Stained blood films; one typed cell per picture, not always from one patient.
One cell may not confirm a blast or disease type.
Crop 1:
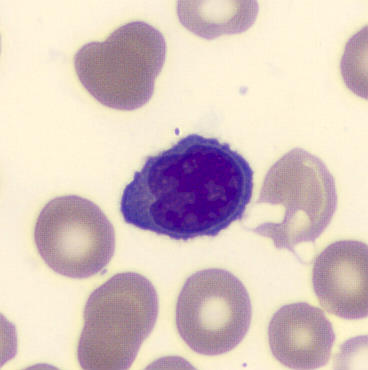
Lymphocyte.
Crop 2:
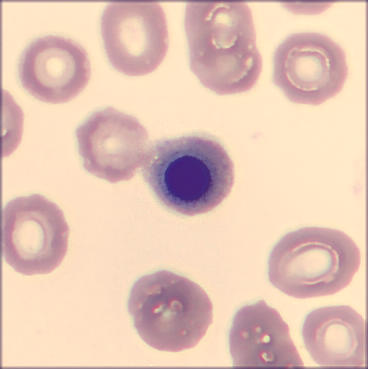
Erythroblast.